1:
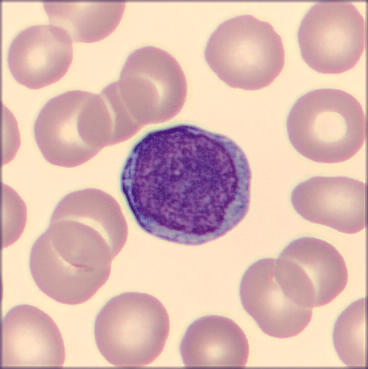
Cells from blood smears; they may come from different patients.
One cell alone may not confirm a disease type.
Lymphocyte.
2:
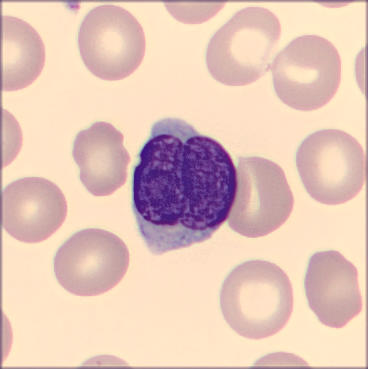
Sézary cell.